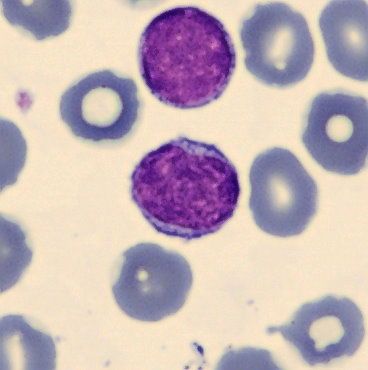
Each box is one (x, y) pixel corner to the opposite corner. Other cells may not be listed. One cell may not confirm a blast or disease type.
Microscope photo of a blood film.
Chronic lymphocytic leukemia cell: (128, 135) to (243, 241)
Chronic lymphocytic leukemia cell: (136, 4) to (237, 110)